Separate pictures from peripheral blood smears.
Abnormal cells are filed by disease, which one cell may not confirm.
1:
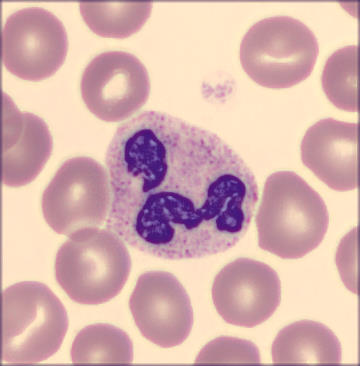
Neutrophil.
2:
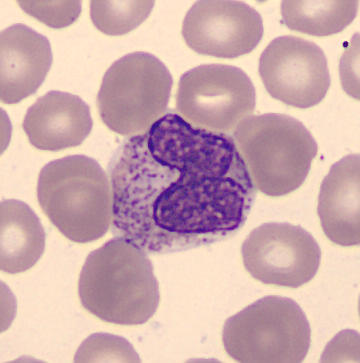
Metamyelocyte.
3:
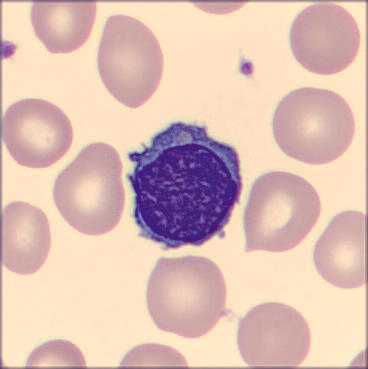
Lymphocyte.